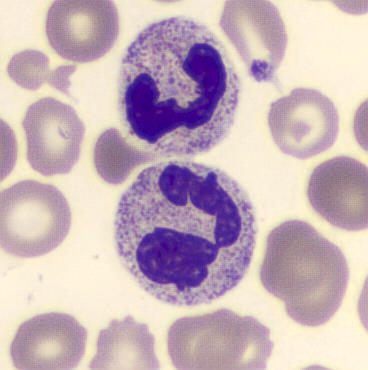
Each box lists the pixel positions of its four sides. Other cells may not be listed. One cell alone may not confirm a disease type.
Stained blood film.
Neutrophil: left=112, top=157, right=259, bottom=309
Neutrophil: left=115, top=13, right=241, bottom=158